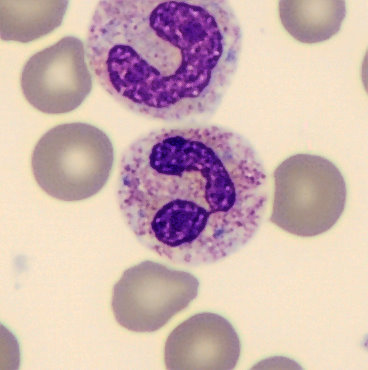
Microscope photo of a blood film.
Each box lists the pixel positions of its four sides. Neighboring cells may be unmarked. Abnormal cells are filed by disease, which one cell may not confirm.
left=84, top=0, right=243, bottom=123: neutrophil
left=113, top=121, right=269, bottom=267: neutrophil